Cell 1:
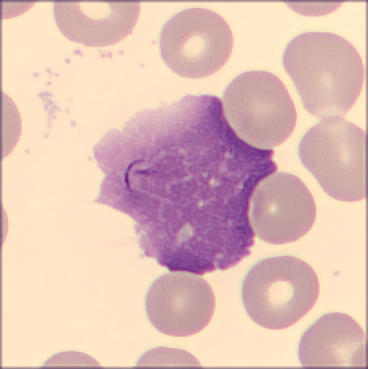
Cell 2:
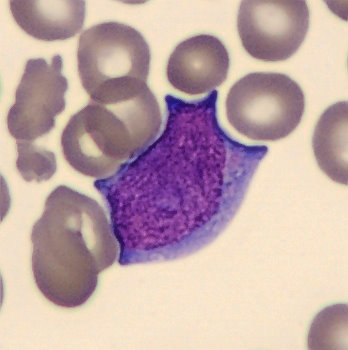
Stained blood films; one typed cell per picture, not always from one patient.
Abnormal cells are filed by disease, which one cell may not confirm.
Cell 1: lysed cell
Cell 2: undifferentiated blast